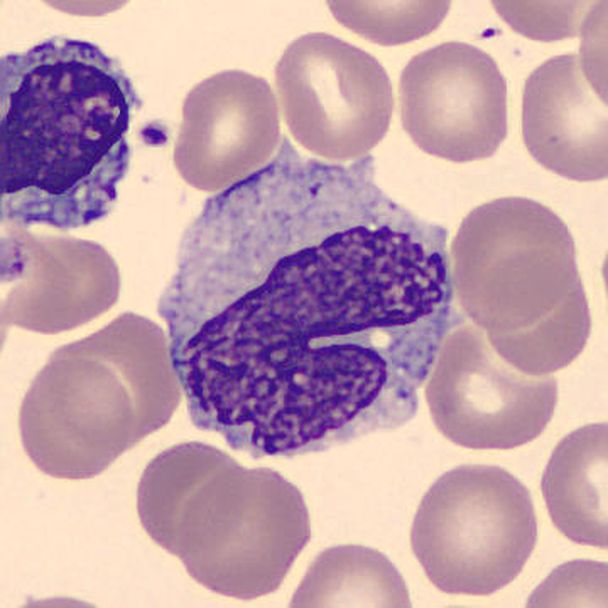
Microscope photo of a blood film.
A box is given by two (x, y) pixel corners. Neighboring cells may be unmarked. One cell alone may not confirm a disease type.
(157, 149)-(457, 462): monocyte